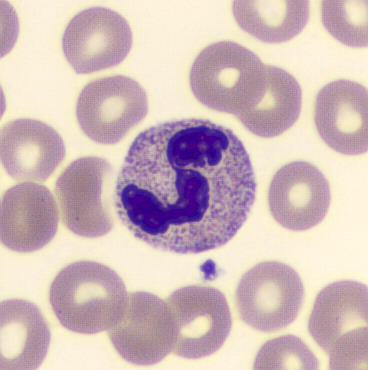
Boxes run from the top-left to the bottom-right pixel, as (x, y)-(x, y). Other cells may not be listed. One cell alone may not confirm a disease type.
Microscope photo of a blood film.
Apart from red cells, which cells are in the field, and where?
Neutrophil: (113, 115)-(259, 257)